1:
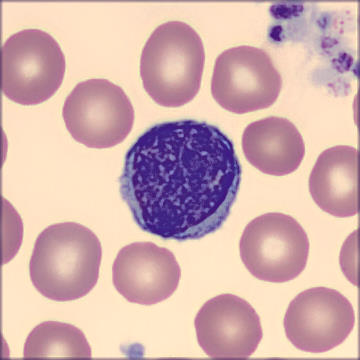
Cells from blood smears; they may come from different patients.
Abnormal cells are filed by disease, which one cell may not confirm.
Chronic lymphocytic leukemia cell.
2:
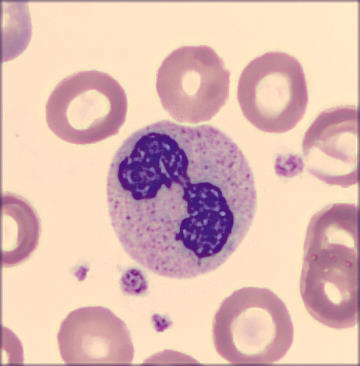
Neutrophil.
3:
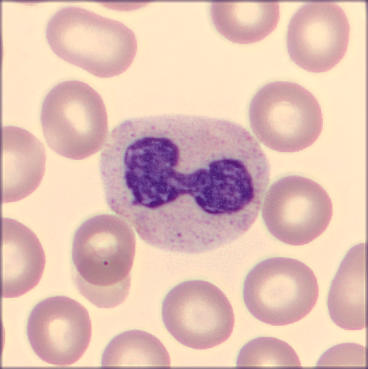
Neutrophil.